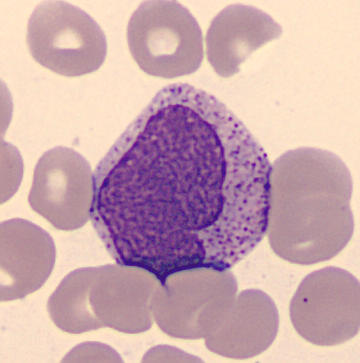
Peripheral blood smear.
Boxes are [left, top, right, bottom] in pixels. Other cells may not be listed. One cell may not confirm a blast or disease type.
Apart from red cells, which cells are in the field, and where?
Promyelocyte: [89, 81, 272, 277]